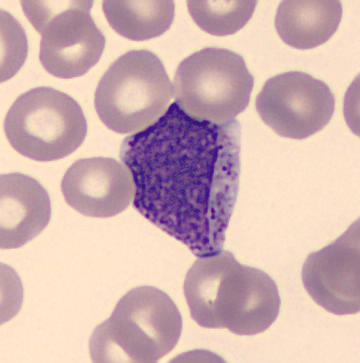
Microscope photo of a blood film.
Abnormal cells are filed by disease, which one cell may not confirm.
Classified as a myelocyte.